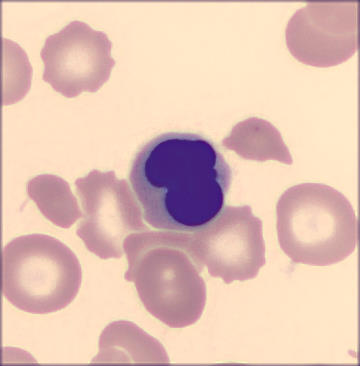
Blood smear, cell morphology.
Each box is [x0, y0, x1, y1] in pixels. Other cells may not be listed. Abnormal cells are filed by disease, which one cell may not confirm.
Erythroblast: [128, 130, 229, 230]